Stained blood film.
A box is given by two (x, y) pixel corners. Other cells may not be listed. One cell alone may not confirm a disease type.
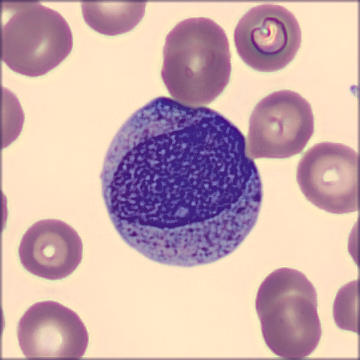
(97, 95)-(265, 269): acute promyelocytic leukemia (AML-M3) cell